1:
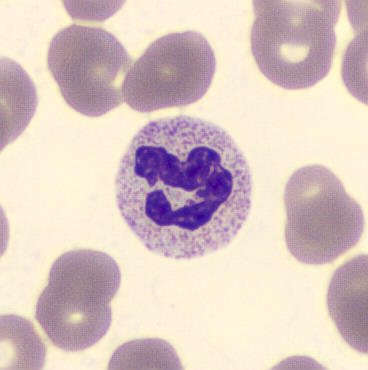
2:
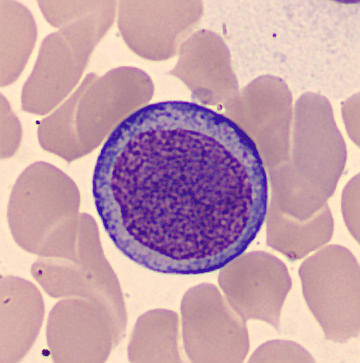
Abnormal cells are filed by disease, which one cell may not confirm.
Separate pictures from peripheral blood smears.
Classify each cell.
1: neutrophil
2: monoblast